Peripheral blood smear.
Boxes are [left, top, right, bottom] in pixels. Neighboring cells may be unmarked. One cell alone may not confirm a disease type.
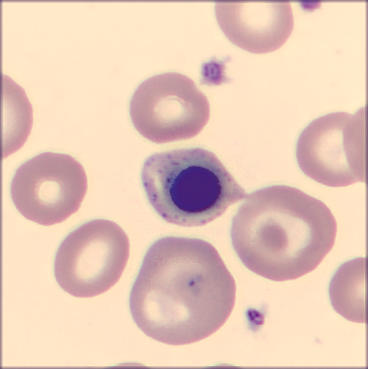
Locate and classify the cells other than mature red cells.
Erythroblast: [140, 146, 240, 227]